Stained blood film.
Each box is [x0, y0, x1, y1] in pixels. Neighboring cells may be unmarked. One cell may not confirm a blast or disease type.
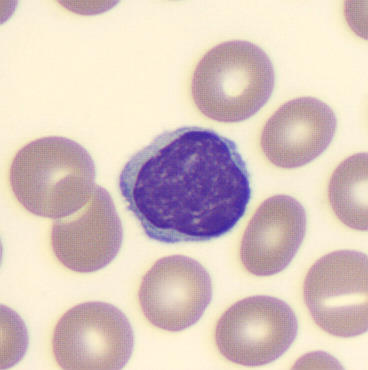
[118, 122, 255, 244]: chronic lymphocytic leukemia cell